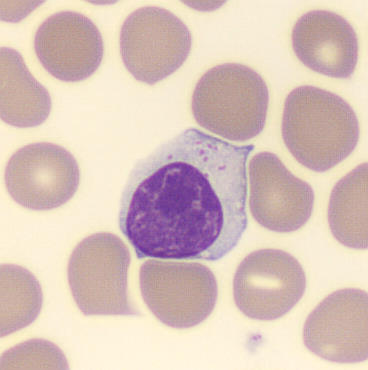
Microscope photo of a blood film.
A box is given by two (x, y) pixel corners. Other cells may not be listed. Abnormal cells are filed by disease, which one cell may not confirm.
Large granular lymphocyte: (117, 126)-(252, 263)